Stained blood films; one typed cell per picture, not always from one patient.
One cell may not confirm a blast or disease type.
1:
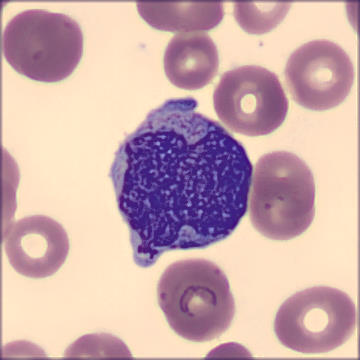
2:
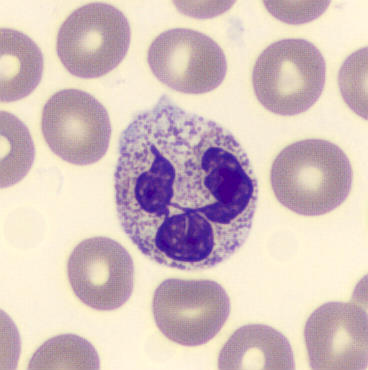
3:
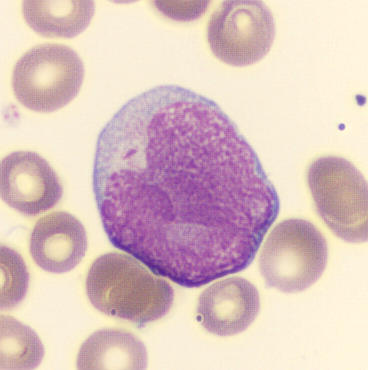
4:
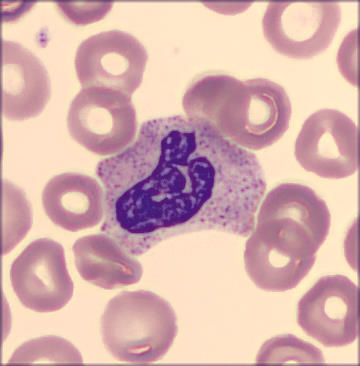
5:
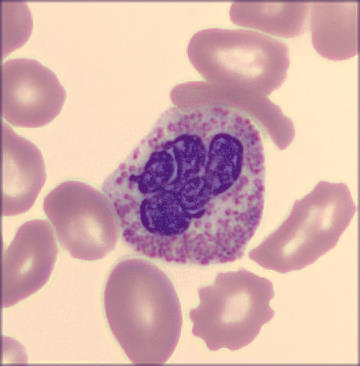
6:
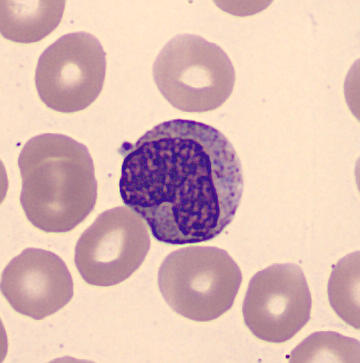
1: acute promyelocytic leukemia (AML-M3) cell
2: neutrophil
3: acute promyelocytic leukemia (AML-M3) cell
4: neutrophil
5: eosinophil
6: metamyelocyte